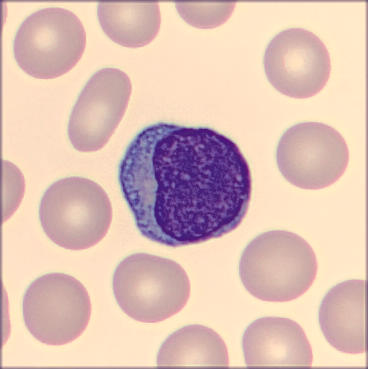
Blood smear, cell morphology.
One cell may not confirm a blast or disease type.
Cell type: chronic lymphocytic leukemia cell.